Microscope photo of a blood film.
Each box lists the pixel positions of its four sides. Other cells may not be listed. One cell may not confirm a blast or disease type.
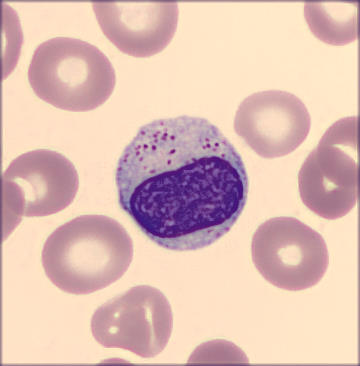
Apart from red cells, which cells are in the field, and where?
Large granular lymphocyte: left=115, top=114, right=251, bottom=255